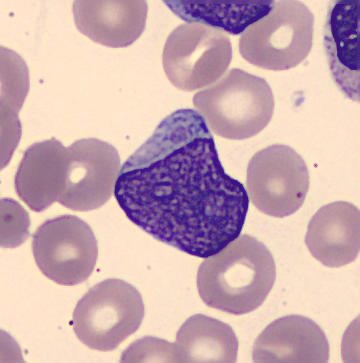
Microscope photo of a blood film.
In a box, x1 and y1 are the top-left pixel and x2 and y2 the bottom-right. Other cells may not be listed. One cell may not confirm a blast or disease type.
Myeloblast: x1=113 y1=108 x2=249 y2=258